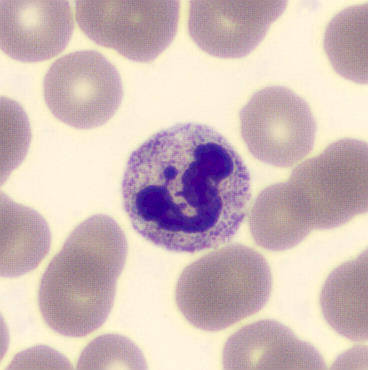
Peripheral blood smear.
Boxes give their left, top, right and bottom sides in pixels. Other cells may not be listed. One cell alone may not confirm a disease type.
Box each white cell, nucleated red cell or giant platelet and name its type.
Neutrophil: left=120, top=119, right=254, bottom=257